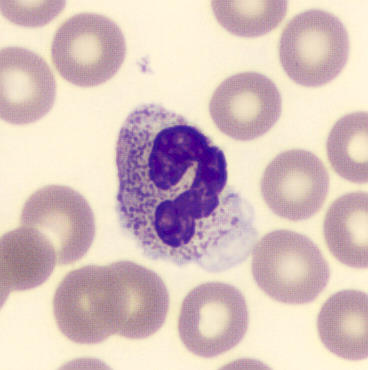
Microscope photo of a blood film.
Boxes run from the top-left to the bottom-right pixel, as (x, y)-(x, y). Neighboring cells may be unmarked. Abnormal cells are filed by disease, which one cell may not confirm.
Neutrophil: (110, 100)-(246, 271)